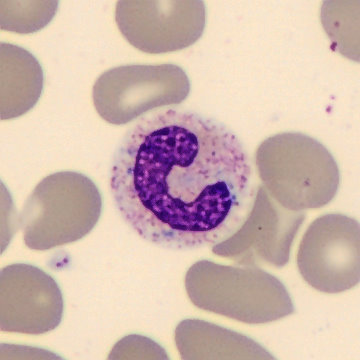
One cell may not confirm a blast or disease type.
Blood smear, cell morphology.
The cell is a neutrophil.